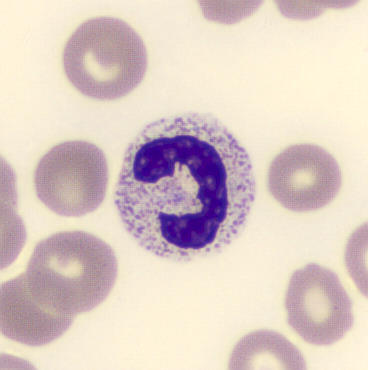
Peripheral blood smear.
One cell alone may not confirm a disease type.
The cell is a neutrophil.